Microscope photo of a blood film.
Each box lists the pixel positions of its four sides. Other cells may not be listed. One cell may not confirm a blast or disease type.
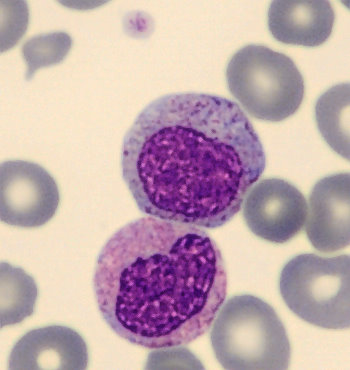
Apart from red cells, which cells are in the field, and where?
Neutrophil: left=90, top=214, right=230, bottom=352
Myelocyte: left=116, top=89, right=265, bottom=231